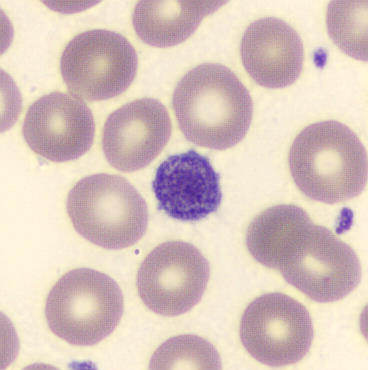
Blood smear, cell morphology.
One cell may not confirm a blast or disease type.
The cell is a giant platelet.